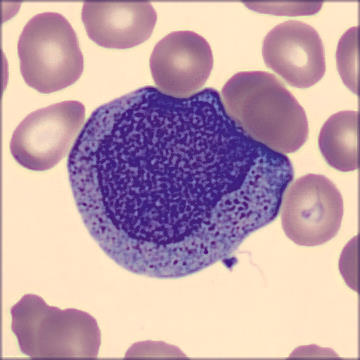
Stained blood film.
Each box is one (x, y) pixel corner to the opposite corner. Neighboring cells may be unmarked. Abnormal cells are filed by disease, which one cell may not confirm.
Acute promyelocytic leukemia (AML-M3) cell: (71, 82) to (291, 281)